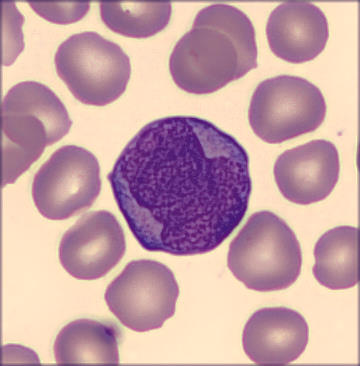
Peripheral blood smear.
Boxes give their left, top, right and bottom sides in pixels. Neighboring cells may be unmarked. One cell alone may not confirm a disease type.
Acute promyelocytic leukemia (AML-M3) cell: left=106, top=114, right=253, bottom=258